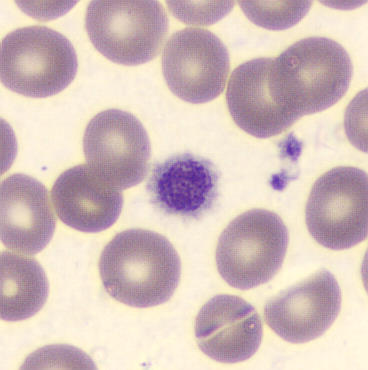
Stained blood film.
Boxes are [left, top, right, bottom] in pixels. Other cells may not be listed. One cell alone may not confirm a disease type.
Giant platelet: [131, 145, 223, 215]